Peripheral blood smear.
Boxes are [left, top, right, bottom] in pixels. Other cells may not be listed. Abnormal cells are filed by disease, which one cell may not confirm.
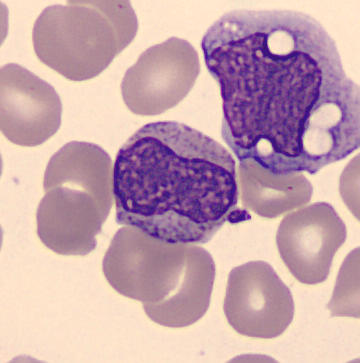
Metamyelocyte: [112, 118, 237, 247]